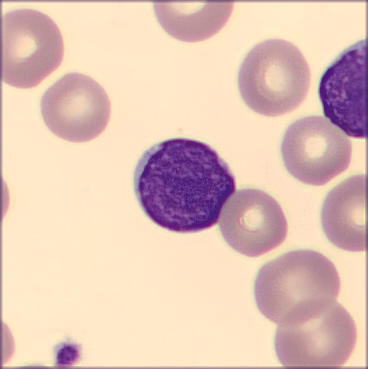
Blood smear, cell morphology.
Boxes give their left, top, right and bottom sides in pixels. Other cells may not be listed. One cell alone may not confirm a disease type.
left=132, top=135, right=234, bottom=233: lymphoblast